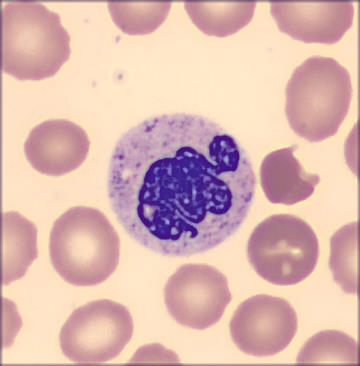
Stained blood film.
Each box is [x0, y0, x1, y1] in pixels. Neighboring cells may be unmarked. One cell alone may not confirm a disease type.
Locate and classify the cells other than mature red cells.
Neutrophil: [105, 111, 256, 260]